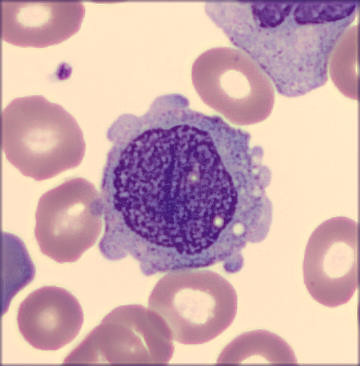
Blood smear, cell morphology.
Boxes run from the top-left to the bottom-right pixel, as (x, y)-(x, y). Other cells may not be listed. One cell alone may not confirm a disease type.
(95, 94)-(273, 276): monocyte
(201, 0)-(358, 98): monocyte